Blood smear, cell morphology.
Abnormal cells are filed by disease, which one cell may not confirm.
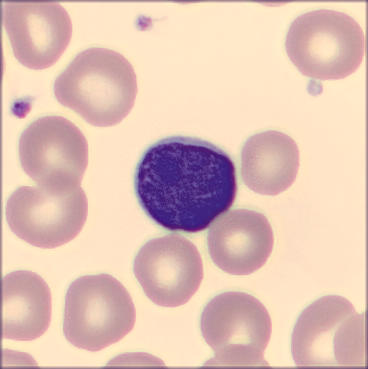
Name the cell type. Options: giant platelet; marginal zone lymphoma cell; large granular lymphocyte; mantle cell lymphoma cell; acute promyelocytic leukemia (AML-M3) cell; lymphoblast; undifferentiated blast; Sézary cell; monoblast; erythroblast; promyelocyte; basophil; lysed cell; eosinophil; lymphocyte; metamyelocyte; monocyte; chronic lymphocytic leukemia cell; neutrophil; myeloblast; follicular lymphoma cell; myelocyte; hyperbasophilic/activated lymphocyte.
Chronic lymphocytic leukemia cell.